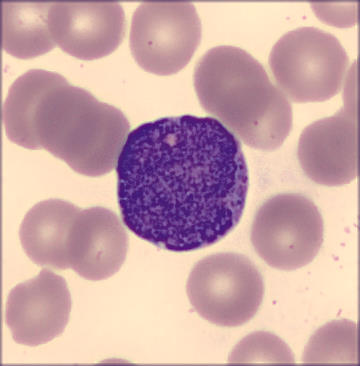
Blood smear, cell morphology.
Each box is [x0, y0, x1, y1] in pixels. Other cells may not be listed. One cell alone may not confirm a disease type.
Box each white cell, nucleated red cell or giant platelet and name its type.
Acute promyelocytic leukemia (AML-M3) cell: [114, 113, 251, 254]